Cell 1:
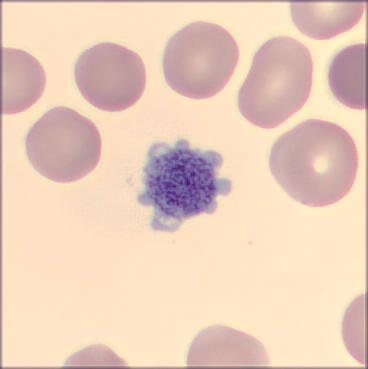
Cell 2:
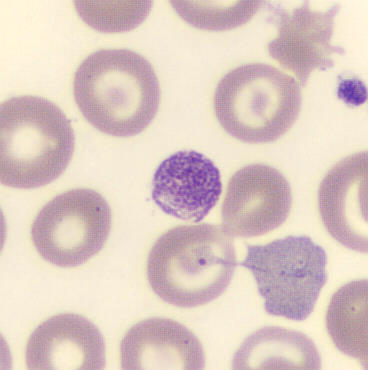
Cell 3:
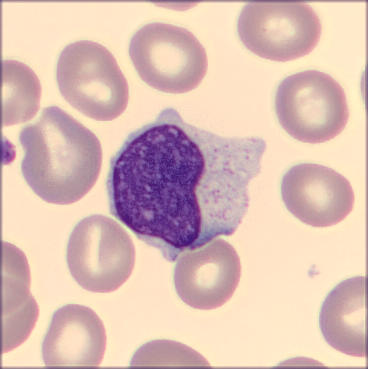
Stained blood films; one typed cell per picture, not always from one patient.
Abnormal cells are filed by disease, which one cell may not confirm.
Cell 1: giant platelet
Cell 2: giant platelet
Cell 3: large granular lymphocyte